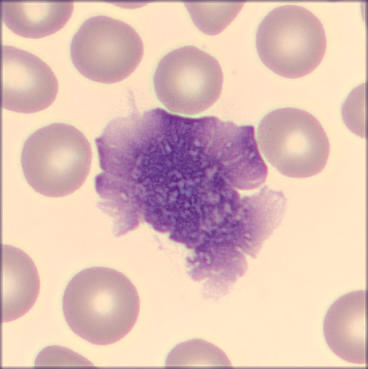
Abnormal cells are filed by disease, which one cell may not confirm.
Microscope photo of a blood film.
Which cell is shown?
The cell is a lysed cell.